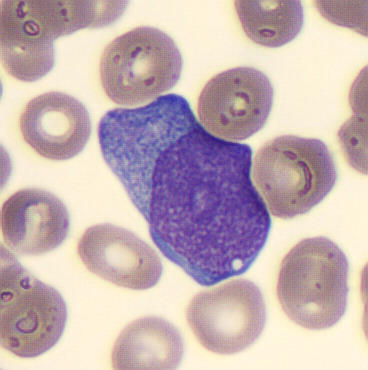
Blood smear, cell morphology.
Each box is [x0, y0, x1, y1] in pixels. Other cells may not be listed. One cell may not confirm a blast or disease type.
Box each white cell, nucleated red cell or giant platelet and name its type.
Myeloblast: [95, 86, 271, 290]